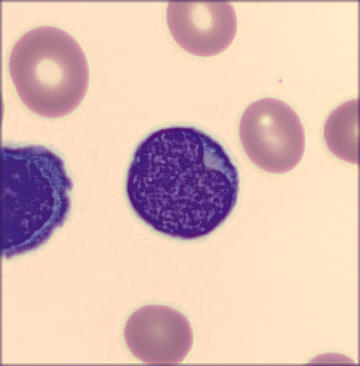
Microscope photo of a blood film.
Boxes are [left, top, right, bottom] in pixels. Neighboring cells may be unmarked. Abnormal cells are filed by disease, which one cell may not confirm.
Lymphoblast: [124, 122, 240, 240]